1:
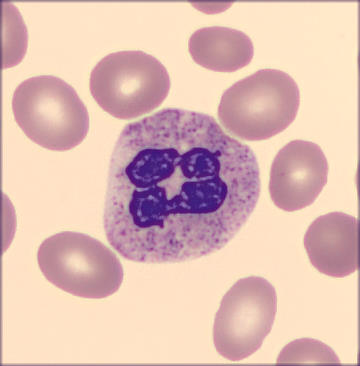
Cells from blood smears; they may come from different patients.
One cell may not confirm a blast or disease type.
Neutrophil.
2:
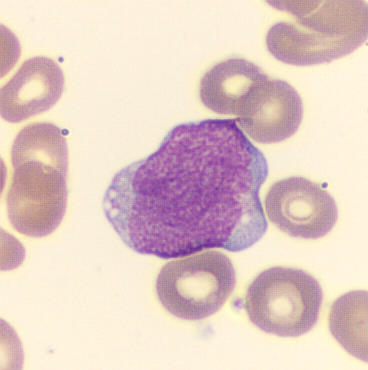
Acute promyelocytic leukemia (AML-M3) cell.